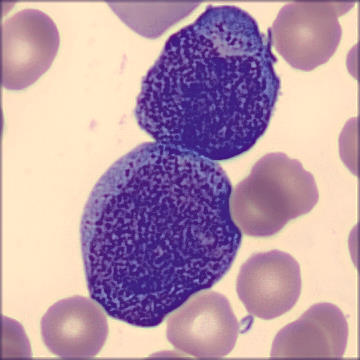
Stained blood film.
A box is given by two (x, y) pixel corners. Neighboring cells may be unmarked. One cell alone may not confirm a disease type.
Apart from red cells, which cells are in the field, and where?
Acute promyelocytic leukemia (AML-M3) cell: (77, 140)-(242, 326)
Acute promyelocytic leukemia (AML-M3) cell: (133, 6)-(282, 162)